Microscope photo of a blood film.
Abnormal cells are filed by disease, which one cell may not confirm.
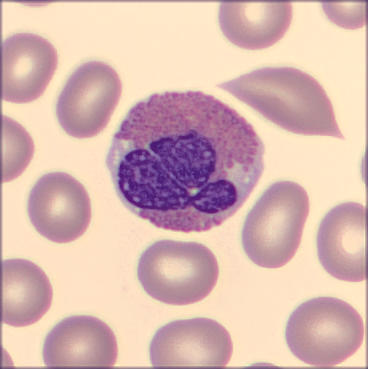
The cell is an eosinophil.